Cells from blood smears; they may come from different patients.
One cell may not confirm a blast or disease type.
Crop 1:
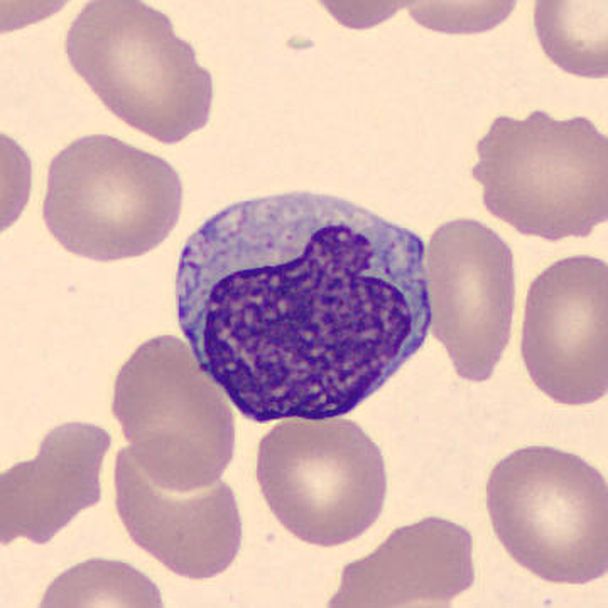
Monocyte.
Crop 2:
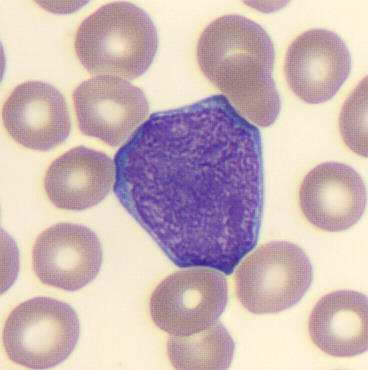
Undifferentiated blast.
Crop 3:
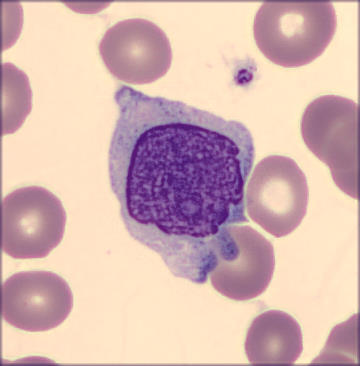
Monocyte.
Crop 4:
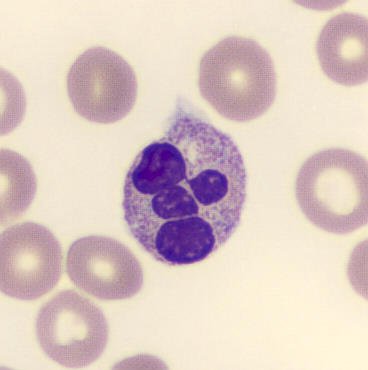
Neutrophil.